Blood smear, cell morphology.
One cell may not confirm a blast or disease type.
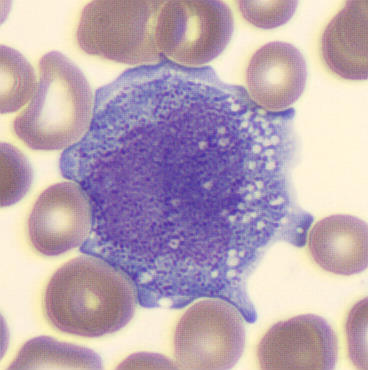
This is a monoblast.